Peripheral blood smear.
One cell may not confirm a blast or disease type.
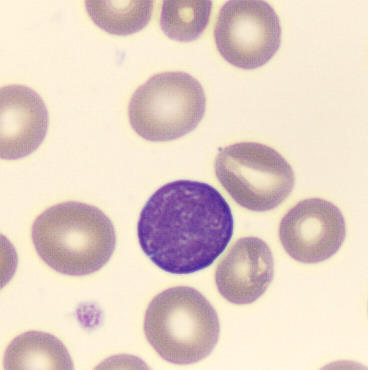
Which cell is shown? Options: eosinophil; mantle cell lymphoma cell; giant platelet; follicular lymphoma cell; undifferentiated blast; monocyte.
Follicular lymphoma cell.